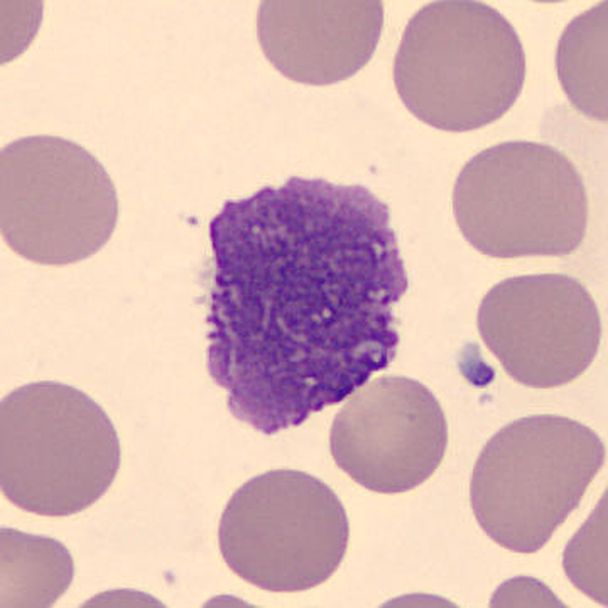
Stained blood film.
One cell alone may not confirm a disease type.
Classified as a lysed cell.